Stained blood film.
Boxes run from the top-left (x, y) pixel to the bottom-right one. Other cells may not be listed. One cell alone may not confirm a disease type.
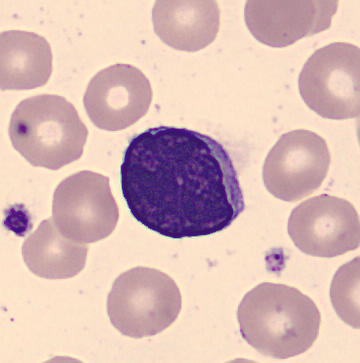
Sézary cell: (119, 123) to (245, 239)